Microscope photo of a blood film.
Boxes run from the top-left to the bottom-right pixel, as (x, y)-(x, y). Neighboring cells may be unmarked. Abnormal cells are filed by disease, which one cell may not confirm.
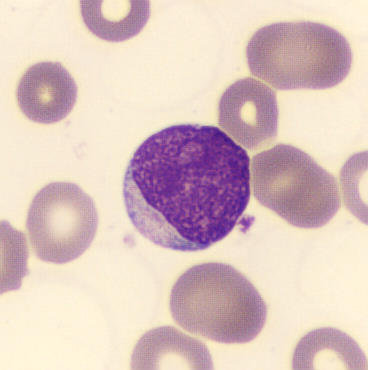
Undifferentiated blast or myeloblast (labeled differently on repeated readings): (118, 120)-(254, 255)